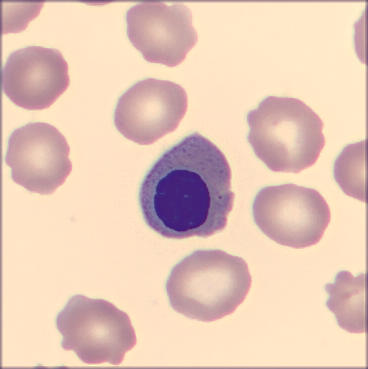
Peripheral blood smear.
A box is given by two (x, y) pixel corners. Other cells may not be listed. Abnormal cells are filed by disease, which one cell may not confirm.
Erythroblast: (137, 134)-(234, 240)